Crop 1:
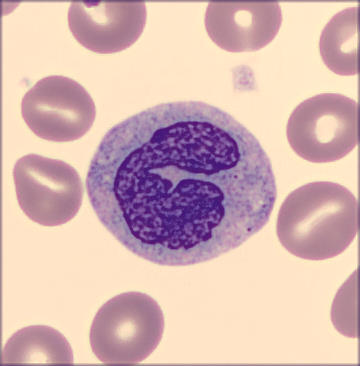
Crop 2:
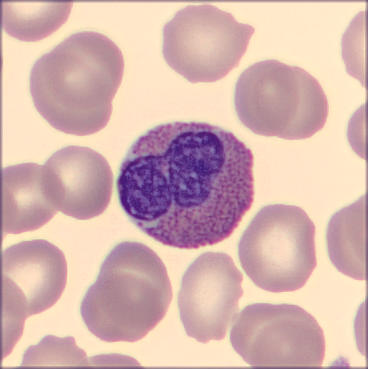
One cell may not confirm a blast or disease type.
Stained blood films; one typed cell per picture, not always from one patient.
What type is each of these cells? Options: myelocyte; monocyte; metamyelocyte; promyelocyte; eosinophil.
Crop 1: monocyte
Crop 2: eosinophil